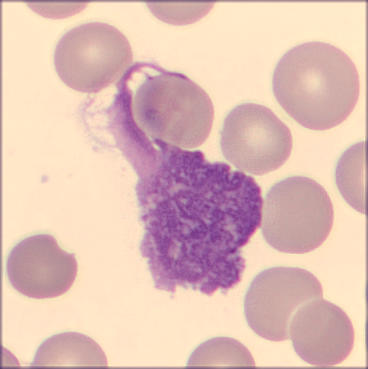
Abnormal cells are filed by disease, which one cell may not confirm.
Stained blood film.
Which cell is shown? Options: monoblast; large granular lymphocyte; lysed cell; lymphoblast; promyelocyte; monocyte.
This is a lysed cell.